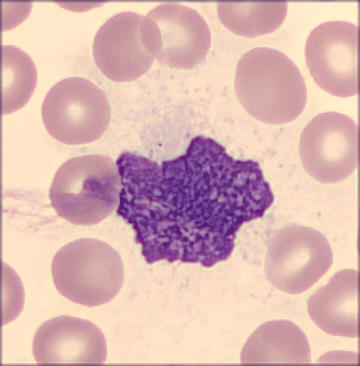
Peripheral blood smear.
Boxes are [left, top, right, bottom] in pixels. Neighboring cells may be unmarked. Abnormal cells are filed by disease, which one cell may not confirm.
Lysed cell: [111, 133, 274, 269]